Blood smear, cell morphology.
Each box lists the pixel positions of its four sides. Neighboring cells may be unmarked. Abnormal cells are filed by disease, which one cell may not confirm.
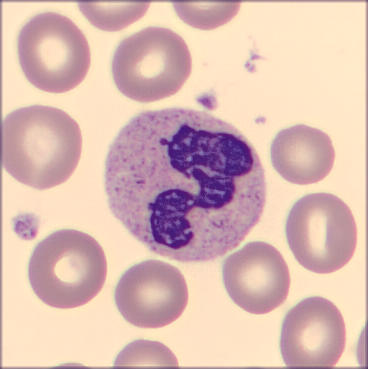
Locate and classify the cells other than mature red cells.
Neutrophil: left=103, top=104, right=267, bottom=262